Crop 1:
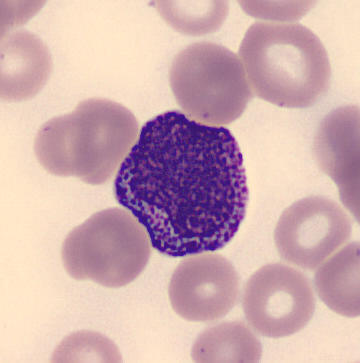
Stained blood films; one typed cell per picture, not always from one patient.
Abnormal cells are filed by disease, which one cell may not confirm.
Metamyelocyte.
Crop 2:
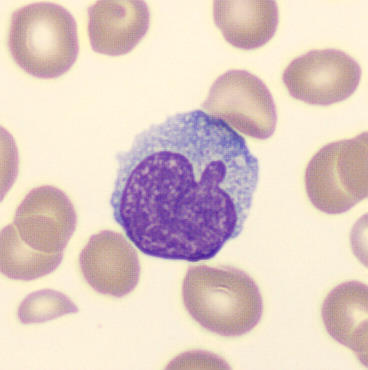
Hyperbasophilic/activated lymphocyte.
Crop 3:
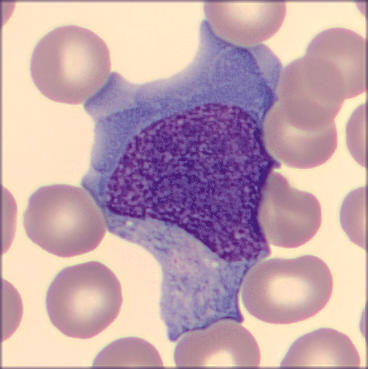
Hyperbasophilic/activated lymphocyte.
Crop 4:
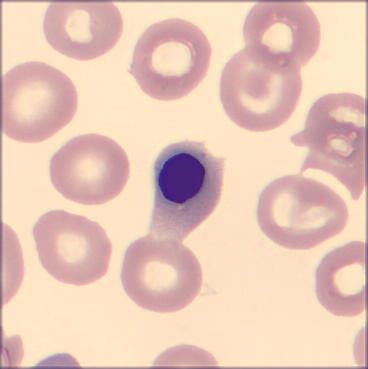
Erythroblast.